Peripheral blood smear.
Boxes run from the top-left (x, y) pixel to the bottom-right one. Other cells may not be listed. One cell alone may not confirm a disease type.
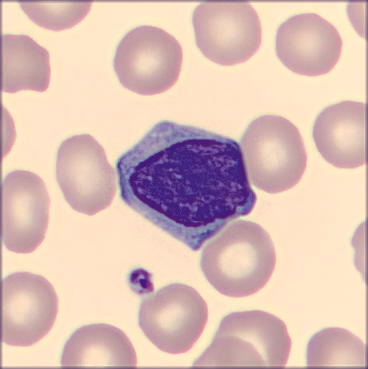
(114, 116) to (253, 251): chronic lymphocytic leukemia cell